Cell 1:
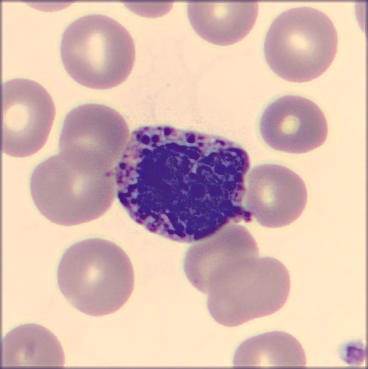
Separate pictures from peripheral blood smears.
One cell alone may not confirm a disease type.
Basophil.
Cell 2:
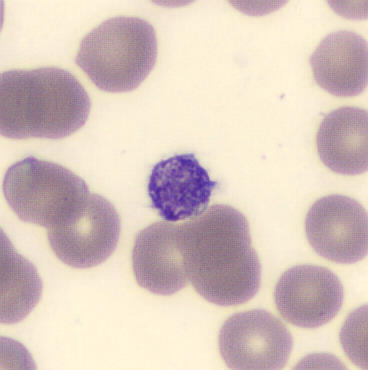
Giant platelet.